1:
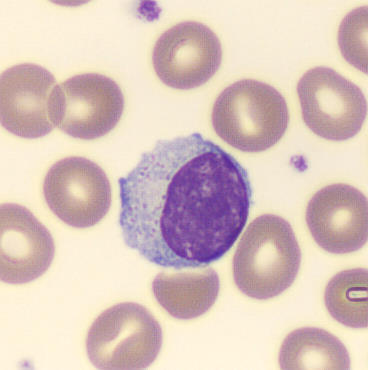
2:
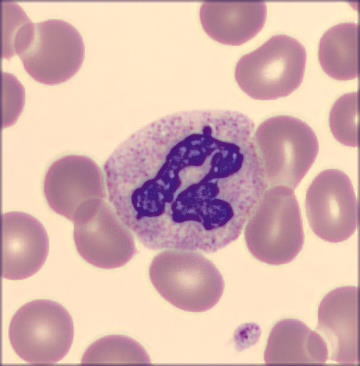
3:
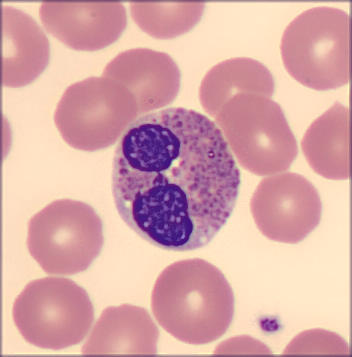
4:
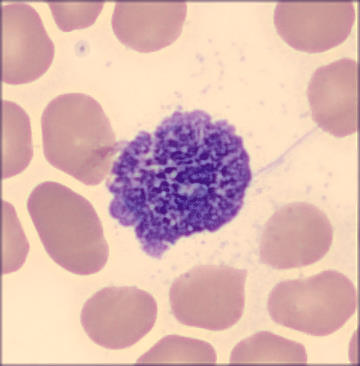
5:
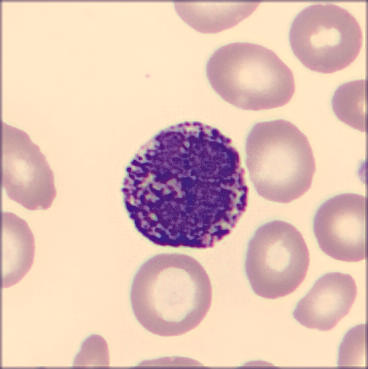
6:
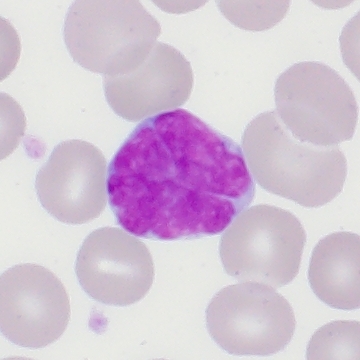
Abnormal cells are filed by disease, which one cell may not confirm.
Stained blood films; one typed cell per picture, not always from one patient.
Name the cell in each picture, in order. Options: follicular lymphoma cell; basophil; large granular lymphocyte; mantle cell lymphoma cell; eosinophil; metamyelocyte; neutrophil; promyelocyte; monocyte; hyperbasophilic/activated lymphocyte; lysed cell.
1: large granular lymphocyte
2: neutrophil
3: eosinophil
4: lysed cell
5: basophil
6: follicular lymphoma cell